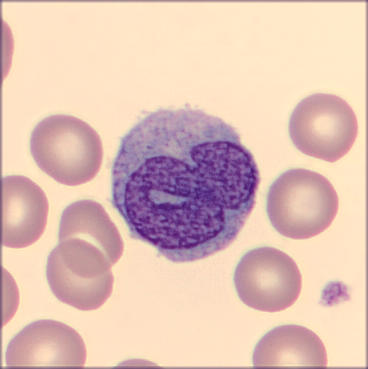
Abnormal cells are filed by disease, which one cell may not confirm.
Stained blood film.
Monocyte.